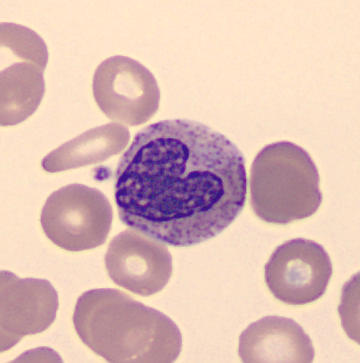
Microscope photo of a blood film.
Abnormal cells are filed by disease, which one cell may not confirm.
Classified as a metamyelocyte.